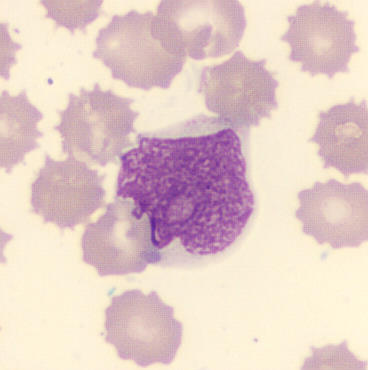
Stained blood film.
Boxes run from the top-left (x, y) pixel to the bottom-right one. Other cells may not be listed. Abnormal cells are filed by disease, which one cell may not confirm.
(114, 114) to (258, 270): undifferentiated blast